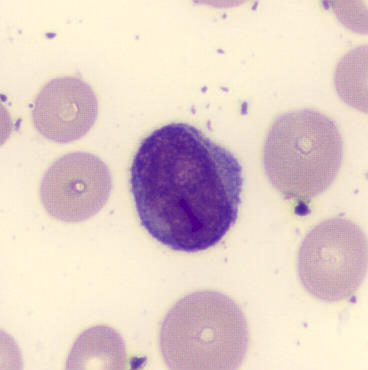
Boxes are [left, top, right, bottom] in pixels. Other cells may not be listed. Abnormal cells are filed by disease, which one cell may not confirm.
Peripheral blood smear.
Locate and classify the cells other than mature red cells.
Lymphoblast: [127, 119, 245, 255]